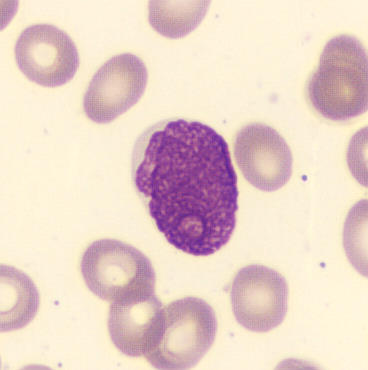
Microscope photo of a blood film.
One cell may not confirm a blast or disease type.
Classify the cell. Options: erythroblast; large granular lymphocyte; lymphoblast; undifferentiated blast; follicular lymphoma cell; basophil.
The cell is a lymphoblast.